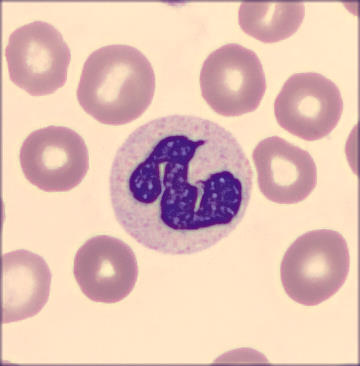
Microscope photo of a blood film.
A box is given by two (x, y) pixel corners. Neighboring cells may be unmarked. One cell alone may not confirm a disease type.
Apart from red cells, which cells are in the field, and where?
Neutrophil: (107, 113)-(252, 258)